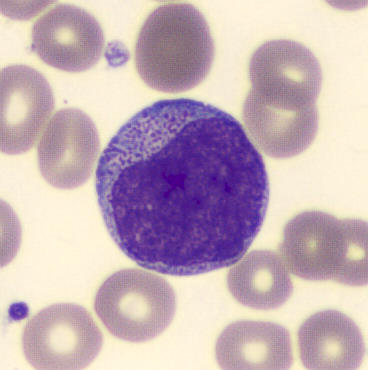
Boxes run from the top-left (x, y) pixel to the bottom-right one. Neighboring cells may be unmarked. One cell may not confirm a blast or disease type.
Blood smear, cell morphology.
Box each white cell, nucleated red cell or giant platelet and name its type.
Promyelocyte: (93, 96) to (271, 279)